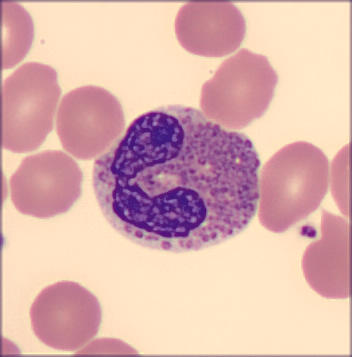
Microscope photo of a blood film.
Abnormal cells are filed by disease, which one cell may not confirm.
Classified as an eosinophil.